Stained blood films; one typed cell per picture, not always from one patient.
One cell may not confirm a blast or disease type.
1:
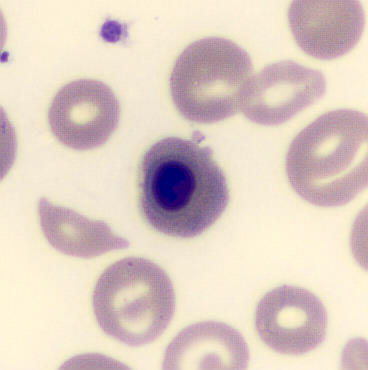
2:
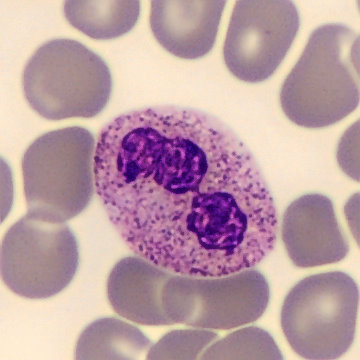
1: erythroblast
2: neutrophil